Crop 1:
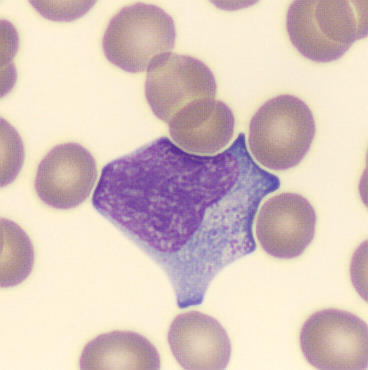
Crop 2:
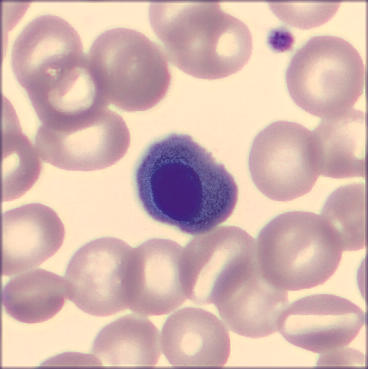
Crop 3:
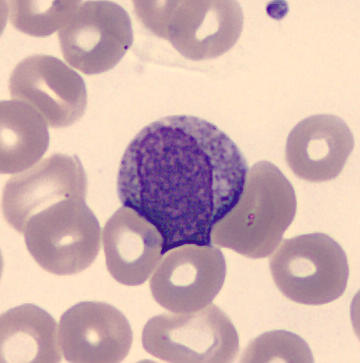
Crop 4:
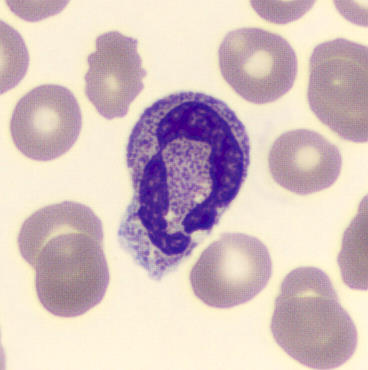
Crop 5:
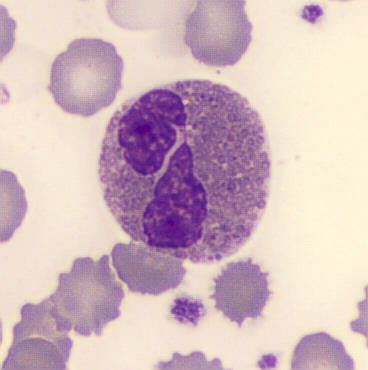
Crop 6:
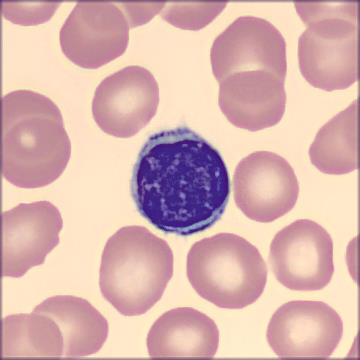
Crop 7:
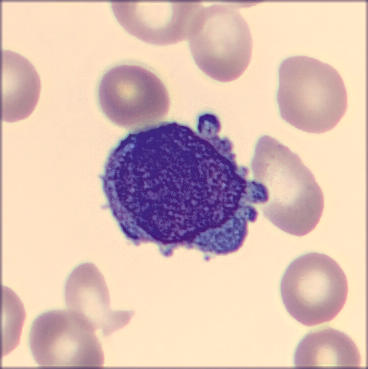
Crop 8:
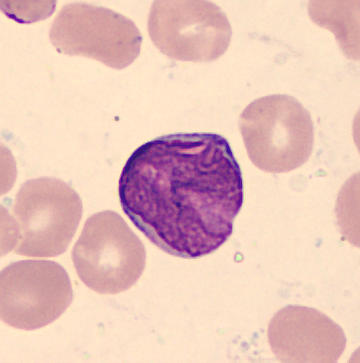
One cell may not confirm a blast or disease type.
Separate pictures from peripheral blood smears.
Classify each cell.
Crop 1: hyperbasophilic/activated lymphocyte
Crop 2: erythroblast
Crop 3: myelocyte
Crop 4: neutrophil
Crop 5: eosinophil
Crop 6: chronic lymphocytic leukemia cell
Crop 7: acute promyelocytic leukemia (AML-M3) cell
Crop 8: undifferentiated blast